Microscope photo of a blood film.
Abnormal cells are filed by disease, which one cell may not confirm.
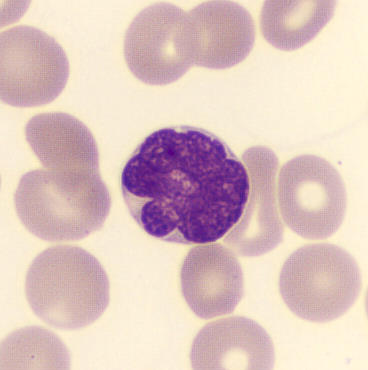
Classified as a myeloblast.